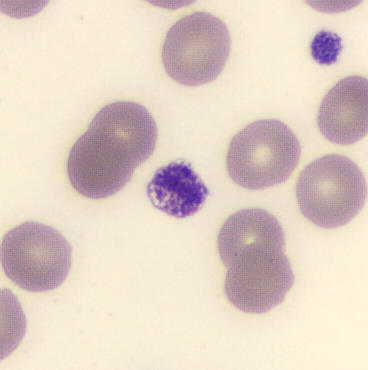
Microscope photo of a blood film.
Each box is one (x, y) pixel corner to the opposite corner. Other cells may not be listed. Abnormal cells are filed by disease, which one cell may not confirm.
Giant platelet: (144, 159) to (209, 219)